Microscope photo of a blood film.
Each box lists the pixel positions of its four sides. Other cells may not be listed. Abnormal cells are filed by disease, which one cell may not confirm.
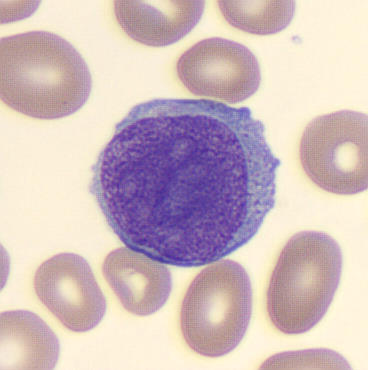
Monoblast: left=87, top=93, right=283, bottom=270